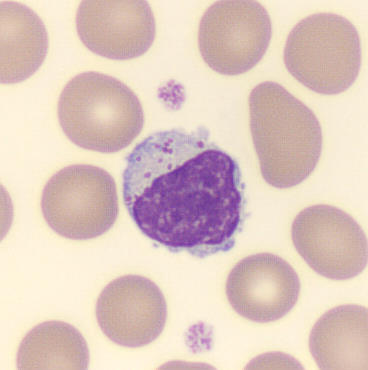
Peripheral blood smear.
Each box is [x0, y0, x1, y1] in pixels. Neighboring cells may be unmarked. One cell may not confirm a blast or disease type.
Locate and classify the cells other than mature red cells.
Large granular lymphocyte: [121, 125, 249, 260]